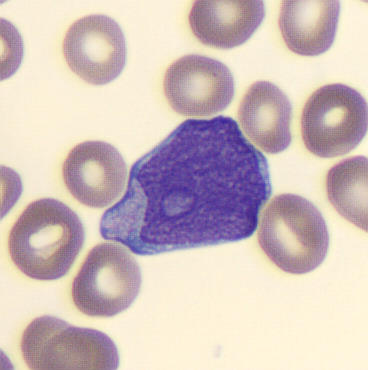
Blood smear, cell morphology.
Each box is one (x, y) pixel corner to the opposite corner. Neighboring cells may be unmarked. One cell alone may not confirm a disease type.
Myeloblast: (96, 112) to (275, 258)